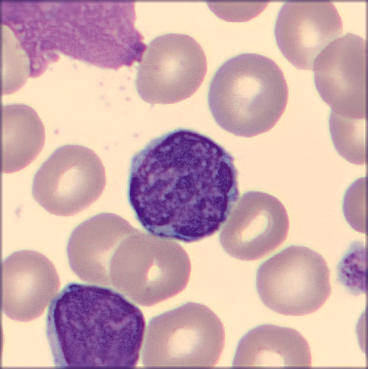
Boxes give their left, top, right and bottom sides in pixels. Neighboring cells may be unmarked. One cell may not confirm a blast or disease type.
Microscope photo of a blood film.
Lysed cell: left=0, top=3, right=161, bottom=54
Chronic lymphocytic leukemia cell: left=126, top=127, right=240, bottom=243